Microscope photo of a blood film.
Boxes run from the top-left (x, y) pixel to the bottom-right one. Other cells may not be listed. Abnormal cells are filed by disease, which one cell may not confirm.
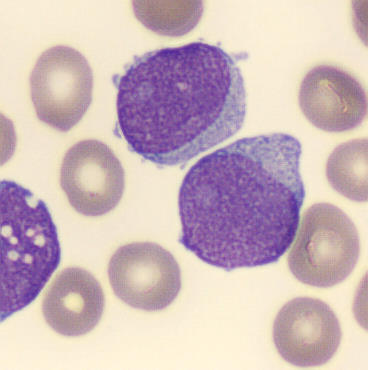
3 cells are marked: undifferentiated blast (3).
Undifferentiated blast: (0, 173) to (62, 331)
Undifferentiated blast: (110, 39) to (247, 169)
Undifferentiated blast: (175, 130) to (308, 271)